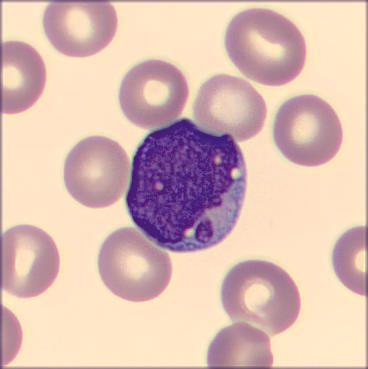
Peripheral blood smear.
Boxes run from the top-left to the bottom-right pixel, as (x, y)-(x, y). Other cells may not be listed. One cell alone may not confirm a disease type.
Myeloblast: (122, 118)-(249, 254)